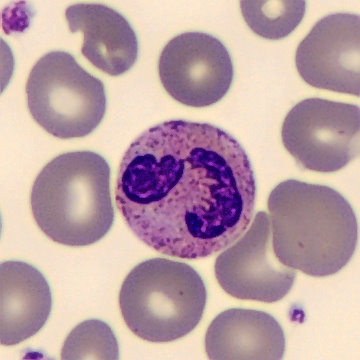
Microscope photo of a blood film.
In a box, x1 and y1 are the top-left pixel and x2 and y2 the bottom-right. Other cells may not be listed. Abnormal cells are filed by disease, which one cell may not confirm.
Neutrophil: x1=112 y1=116 x2=259 y2=260